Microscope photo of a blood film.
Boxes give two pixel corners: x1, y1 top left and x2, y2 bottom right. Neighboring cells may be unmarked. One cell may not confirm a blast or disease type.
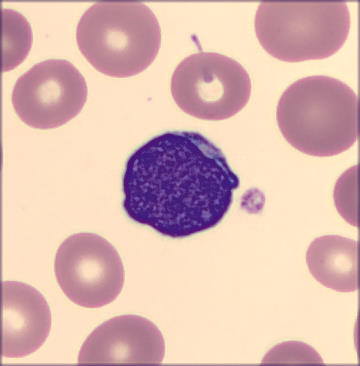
Lymphoblast: x1=121 y1=127 x2=238 y2=240